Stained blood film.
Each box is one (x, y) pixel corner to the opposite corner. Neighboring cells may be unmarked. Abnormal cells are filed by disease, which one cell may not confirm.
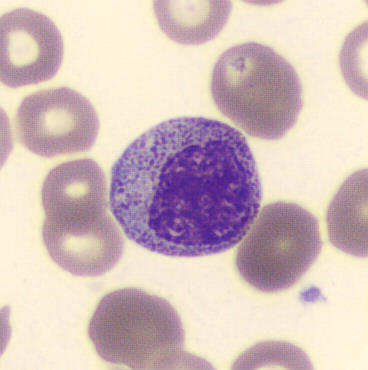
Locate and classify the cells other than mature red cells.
Promyelocyte: (107, 114) to (264, 261)